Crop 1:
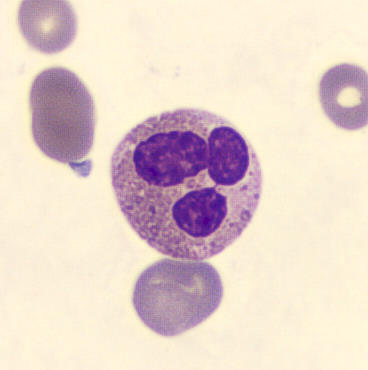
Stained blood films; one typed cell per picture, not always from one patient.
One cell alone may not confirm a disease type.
Eosinophil.
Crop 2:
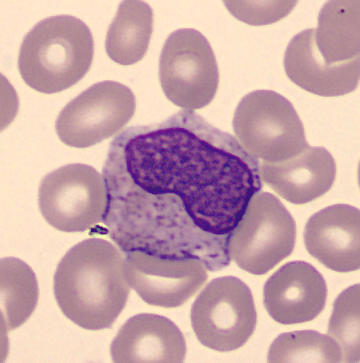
Metamyelocyte.